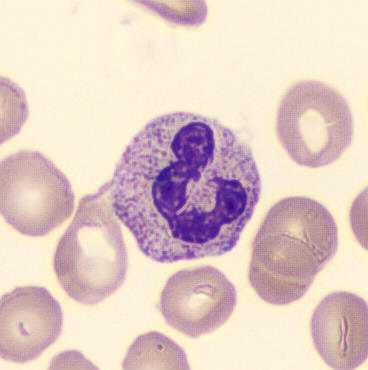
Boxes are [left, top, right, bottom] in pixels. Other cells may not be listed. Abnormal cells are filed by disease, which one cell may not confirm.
Peripheral blood smear.
[108, 108, 263, 265]: neutrophil